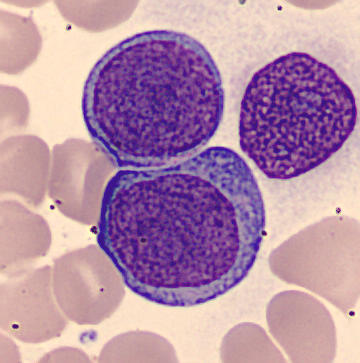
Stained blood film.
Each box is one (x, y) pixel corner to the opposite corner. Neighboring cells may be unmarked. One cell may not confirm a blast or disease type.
Monoblast: (80, 30) to (225, 170)
Monoblast: (94, 145) to (266, 310)